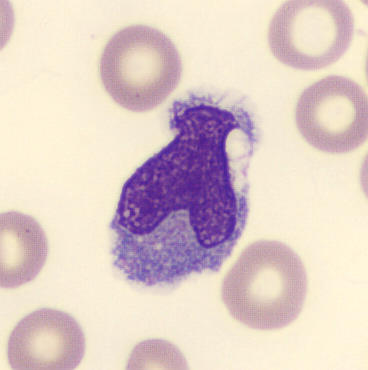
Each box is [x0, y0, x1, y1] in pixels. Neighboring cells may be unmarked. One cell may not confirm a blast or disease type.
Peripheral blood smear.
Monocyte: [104, 86, 259, 298]